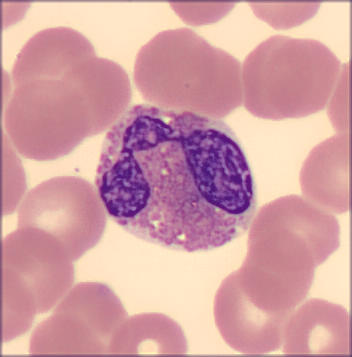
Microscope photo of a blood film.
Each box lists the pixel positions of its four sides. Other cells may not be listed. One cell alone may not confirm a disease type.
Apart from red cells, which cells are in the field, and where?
Eosinophil: left=95, top=101, right=255, bottom=253